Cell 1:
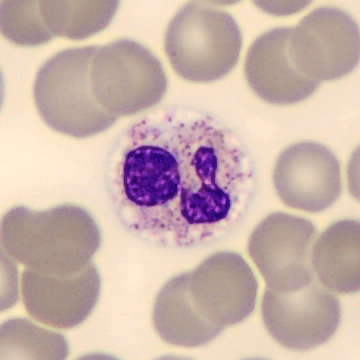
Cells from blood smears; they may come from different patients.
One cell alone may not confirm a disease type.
Neutrophil.
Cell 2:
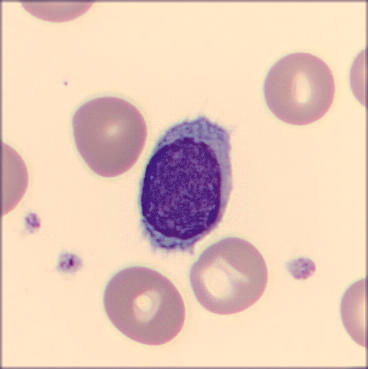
Marginal zone lymphoma cell.